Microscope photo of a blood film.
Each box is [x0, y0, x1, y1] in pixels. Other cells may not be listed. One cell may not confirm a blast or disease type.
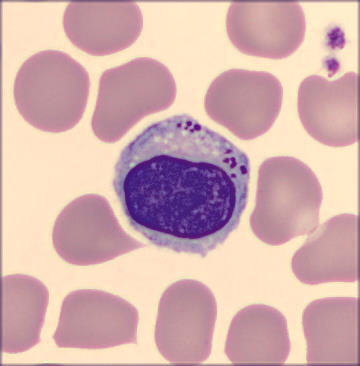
Large granular lymphocyte: [113, 113, 252, 259]